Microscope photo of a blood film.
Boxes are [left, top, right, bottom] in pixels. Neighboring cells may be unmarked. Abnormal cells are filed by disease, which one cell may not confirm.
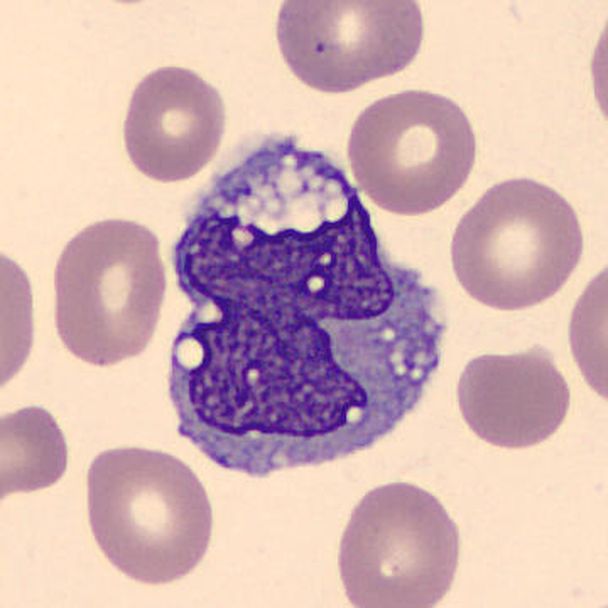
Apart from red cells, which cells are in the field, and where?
Monoblast: [164, 126, 443, 480]